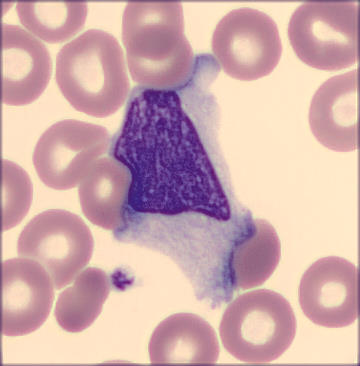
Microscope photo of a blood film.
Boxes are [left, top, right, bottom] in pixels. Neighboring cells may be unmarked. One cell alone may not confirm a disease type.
Hyperbasophilic/activated lymphocyte: [78, 19, 228, 250]